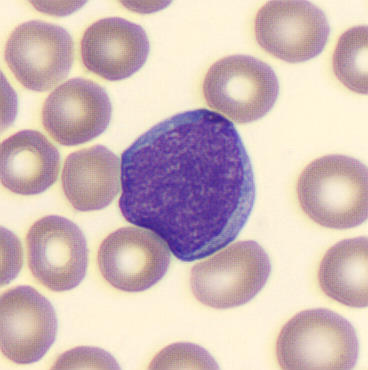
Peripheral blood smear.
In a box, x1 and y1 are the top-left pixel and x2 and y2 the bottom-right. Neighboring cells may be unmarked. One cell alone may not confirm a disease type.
Myeloblast: x1=117 y1=105 x2=260 y2=263